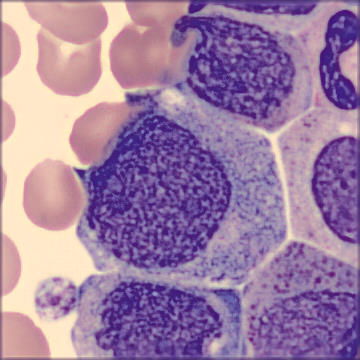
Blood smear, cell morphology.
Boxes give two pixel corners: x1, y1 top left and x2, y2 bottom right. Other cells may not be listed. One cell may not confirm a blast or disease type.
x1=78 y1=92 x2=282 y2=286: myelocyte
x1=179 y1=0 x2=309 y2=109: metamyelocyte